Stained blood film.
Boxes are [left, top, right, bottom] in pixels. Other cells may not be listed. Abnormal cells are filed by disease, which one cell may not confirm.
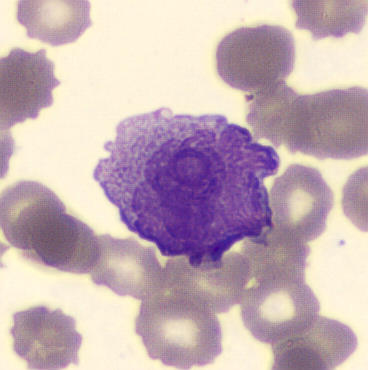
[92, 105, 279, 269]: acute promyelocytic leukemia (AML-M3) cell